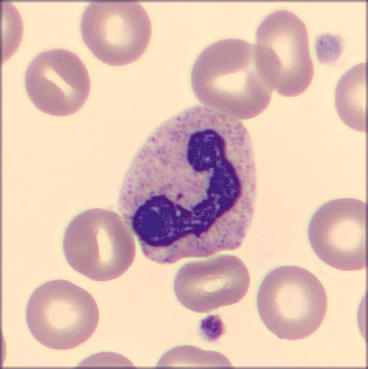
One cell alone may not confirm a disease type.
Blood smear, cell morphology.
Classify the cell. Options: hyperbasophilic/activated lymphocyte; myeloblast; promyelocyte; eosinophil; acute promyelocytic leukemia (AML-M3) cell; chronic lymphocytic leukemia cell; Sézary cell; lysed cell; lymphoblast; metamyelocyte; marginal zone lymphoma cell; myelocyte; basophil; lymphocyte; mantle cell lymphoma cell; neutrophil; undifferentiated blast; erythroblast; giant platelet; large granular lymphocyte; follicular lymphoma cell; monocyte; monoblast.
The cell is a neutrophil.